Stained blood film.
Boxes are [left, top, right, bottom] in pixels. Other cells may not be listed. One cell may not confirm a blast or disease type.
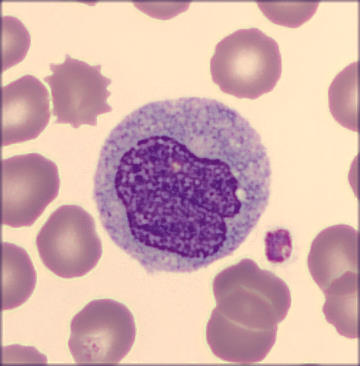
[91, 95, 272, 275]: monocyte